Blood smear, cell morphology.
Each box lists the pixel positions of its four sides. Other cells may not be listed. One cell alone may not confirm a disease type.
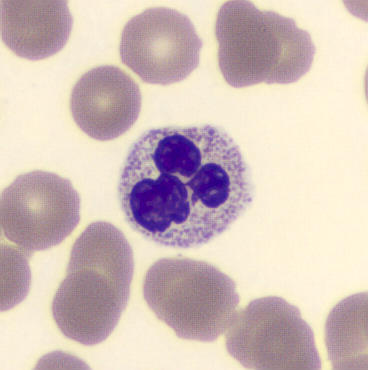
Neutrophil: left=116, top=121, right=255, bottom=251